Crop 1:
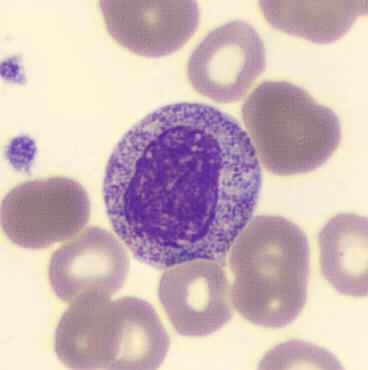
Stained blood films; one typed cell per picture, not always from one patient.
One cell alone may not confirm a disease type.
Myelocyte.
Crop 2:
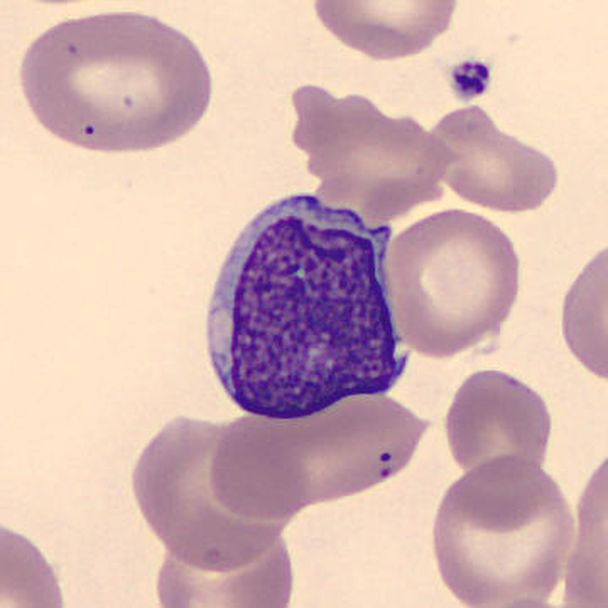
Myeloblast.